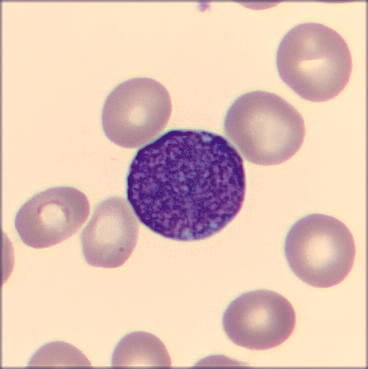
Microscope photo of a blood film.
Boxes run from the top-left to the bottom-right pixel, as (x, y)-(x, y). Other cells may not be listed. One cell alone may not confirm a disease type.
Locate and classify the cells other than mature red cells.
Lymphoblast: (124, 125)-(247, 242)